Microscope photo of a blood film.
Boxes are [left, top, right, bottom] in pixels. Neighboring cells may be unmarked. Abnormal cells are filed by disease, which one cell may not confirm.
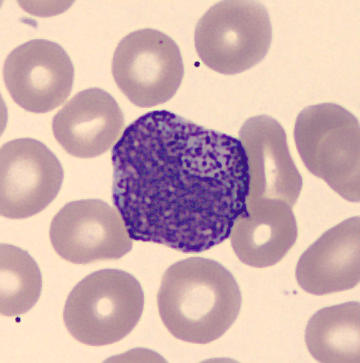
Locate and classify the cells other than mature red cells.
Promyelocyte: [108, 106, 252, 253]